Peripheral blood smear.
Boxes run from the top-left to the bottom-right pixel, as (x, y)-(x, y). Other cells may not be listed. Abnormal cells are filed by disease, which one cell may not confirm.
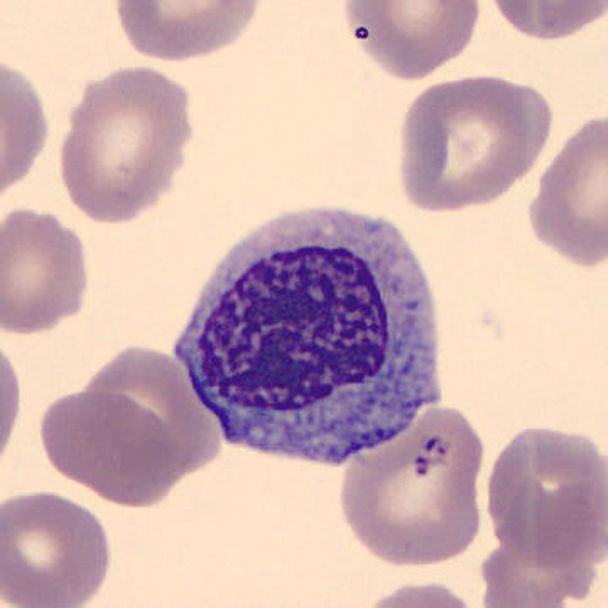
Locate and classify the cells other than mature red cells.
Myelocyte: (99, 201)-(479, 445)